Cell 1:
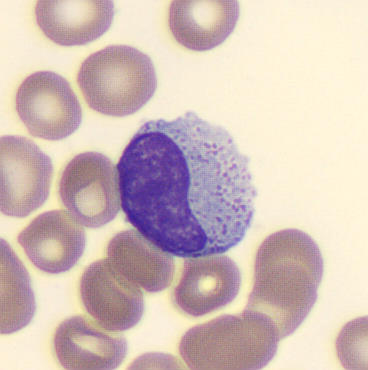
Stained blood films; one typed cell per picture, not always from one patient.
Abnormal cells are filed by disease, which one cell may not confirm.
Large granular lymphocyte.
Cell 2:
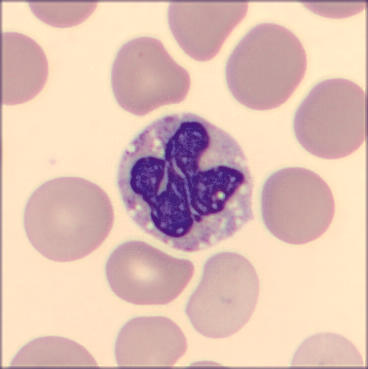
Neutrophil.
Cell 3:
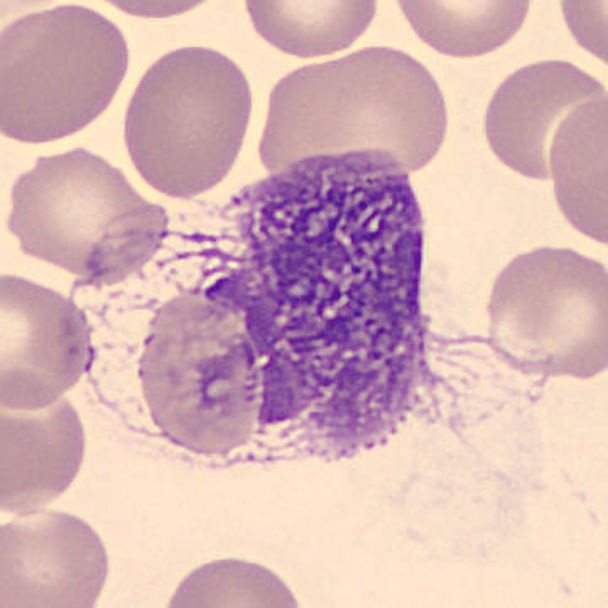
Lysed cell.